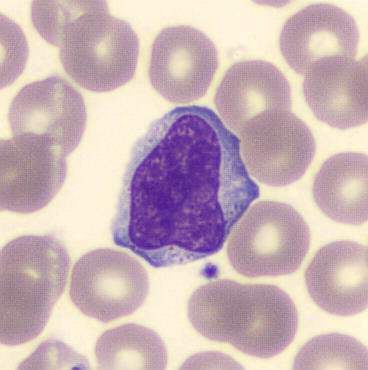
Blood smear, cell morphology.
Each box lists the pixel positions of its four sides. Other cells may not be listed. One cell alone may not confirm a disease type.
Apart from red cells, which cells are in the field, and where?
Hyperbasophilic/activated lymphocyte: left=110, top=105, right=257, bottom=268